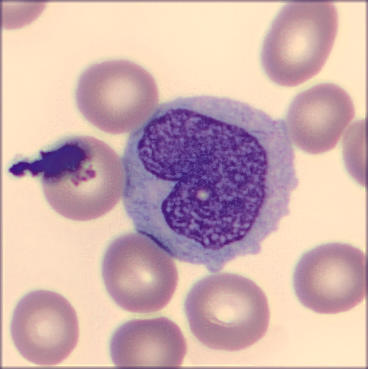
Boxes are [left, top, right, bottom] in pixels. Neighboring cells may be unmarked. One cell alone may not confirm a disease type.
Microscope photo of a blood film.
Monocyte: [119, 93, 297, 269]